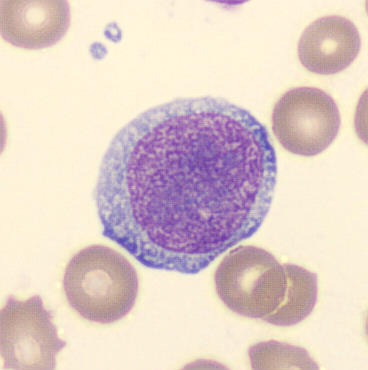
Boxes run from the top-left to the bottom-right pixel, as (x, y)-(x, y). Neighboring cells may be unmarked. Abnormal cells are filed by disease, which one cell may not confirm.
Blood smear, cell morphology.
Monoblast: (92, 91)-(281, 278)
Monoblast: (180, 0)-(268, 9)